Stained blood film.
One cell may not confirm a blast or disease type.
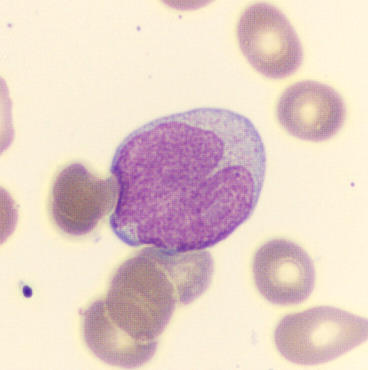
Cell type: acute promyelocytic leukemia (AML-M3) cell.